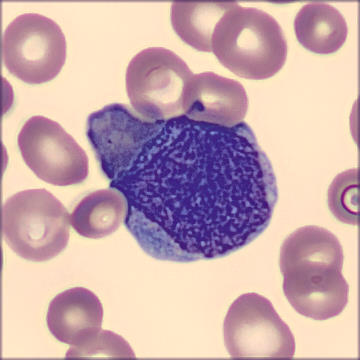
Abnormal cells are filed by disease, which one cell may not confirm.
Microscope photo of a blood film.
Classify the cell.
This is an acute promyelocytic leukemia (AML-M3) cell.